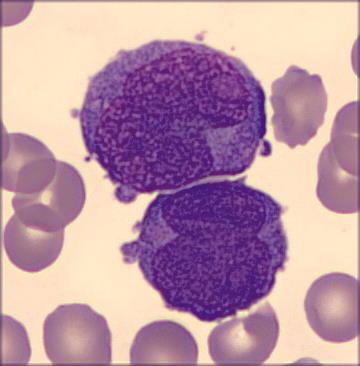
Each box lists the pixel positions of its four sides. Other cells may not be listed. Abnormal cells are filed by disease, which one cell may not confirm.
Microscope photo of a blood film.
Acute promyelocytic leukemia (AML-M3) cell: left=79, top=35, right=266, bottom=198
Acute promyelocytic leukemia (AML-M3) cell: left=119, top=176, right=291, bottom=322